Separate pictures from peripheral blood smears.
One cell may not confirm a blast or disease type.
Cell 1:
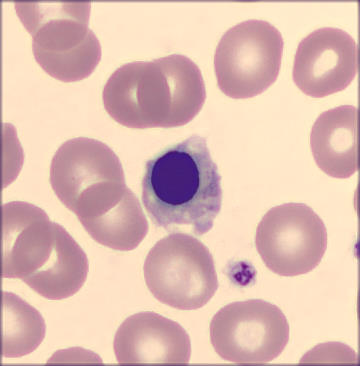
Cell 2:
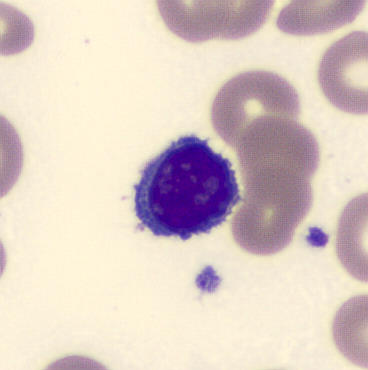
Cell 1: erythroblast
Cell 2: lymphocyte